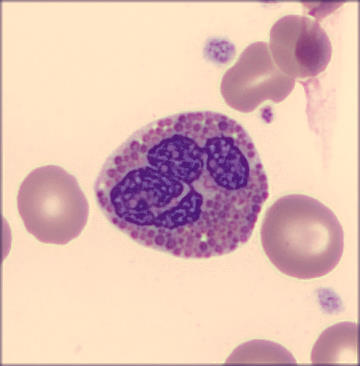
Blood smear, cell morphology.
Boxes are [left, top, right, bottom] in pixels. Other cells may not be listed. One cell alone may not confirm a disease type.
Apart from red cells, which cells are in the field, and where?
Eosinophil: [92, 107, 270, 261]